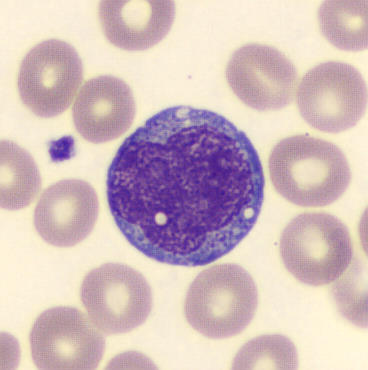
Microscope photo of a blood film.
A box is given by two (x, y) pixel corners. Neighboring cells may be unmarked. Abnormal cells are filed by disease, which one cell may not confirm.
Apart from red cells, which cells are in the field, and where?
Monocyte: (103, 103)-(268, 269)